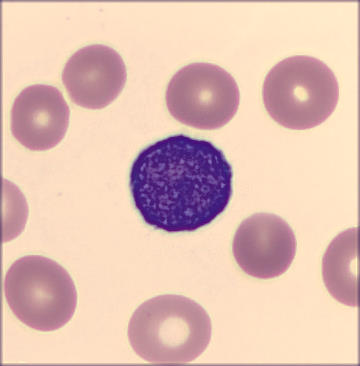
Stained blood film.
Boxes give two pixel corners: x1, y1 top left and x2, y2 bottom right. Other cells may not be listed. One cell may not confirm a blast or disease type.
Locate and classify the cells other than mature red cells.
Lymphoblast: x1=126 y1=132 x2=234 y2=233